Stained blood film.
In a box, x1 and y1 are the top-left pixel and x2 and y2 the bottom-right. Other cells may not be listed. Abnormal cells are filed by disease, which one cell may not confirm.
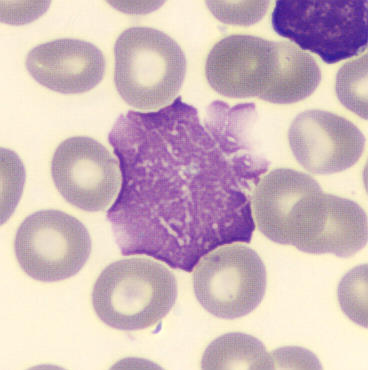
Lysed cell: x1=99 y1=92 x2=268 y2=273